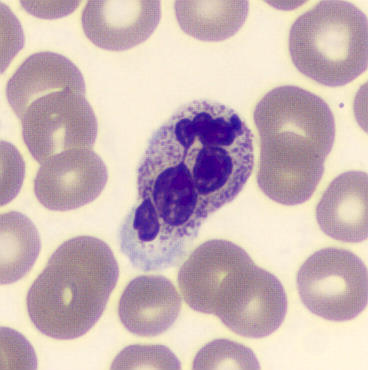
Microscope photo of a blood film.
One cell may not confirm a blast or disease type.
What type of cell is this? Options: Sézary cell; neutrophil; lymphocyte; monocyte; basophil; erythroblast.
Neutrophil.